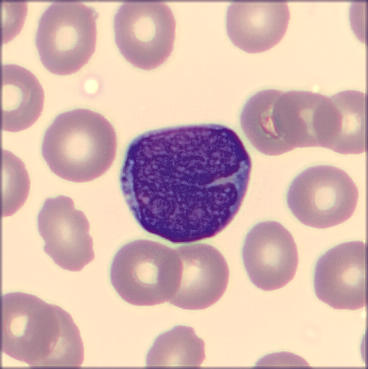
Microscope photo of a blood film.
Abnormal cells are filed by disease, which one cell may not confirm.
This is a lymphoblast.